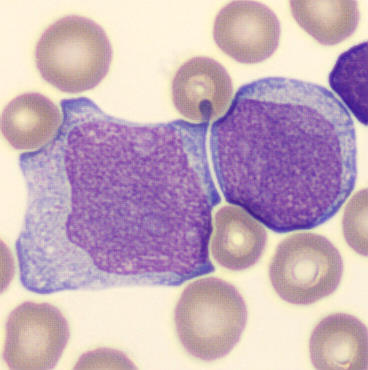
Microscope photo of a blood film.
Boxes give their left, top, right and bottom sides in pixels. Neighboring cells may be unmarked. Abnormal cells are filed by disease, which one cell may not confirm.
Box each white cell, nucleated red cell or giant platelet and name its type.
Monoblast: left=14, top=94, right=219, bottom=293
Monoblast: left=215, top=63, right=355, bottom=225